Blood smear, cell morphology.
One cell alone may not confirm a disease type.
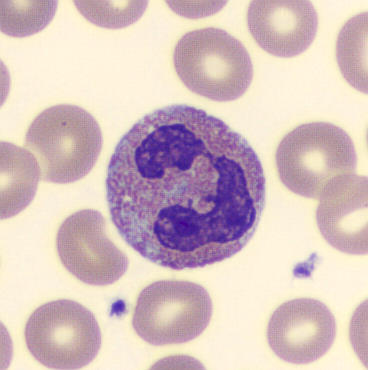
Eosinophil.